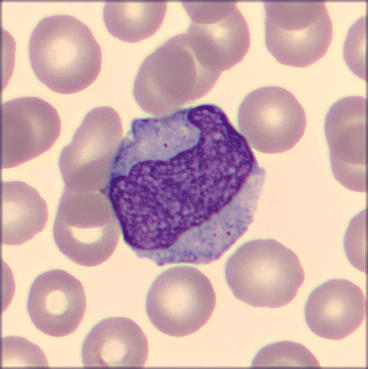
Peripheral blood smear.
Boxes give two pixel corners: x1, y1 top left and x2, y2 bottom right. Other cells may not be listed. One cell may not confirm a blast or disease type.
Monocyte: x1=102 y1=104 x2=265 y2=267